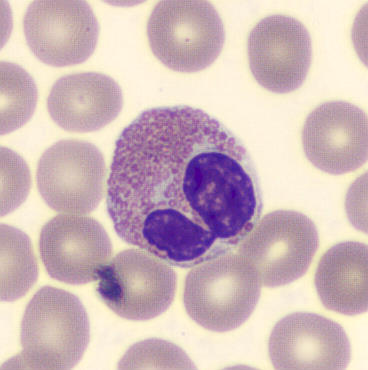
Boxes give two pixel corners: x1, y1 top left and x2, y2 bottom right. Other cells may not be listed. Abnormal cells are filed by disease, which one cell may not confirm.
Peripheral blood smear.
x1=103 y1=103 x2=262 y2=269: eosinophil